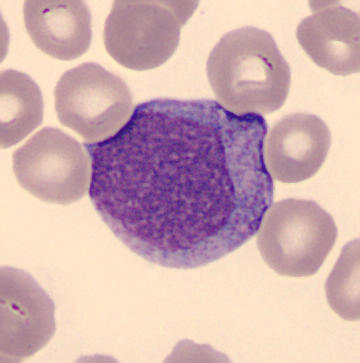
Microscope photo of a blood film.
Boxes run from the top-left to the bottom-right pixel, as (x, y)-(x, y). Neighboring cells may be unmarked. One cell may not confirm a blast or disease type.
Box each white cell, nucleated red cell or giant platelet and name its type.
Monocyte: (83, 94)-(275, 271)